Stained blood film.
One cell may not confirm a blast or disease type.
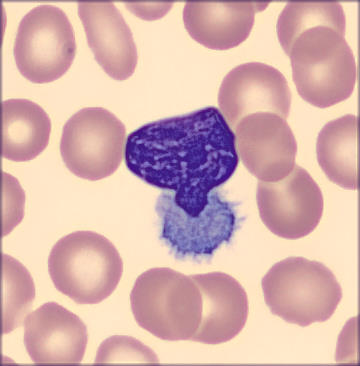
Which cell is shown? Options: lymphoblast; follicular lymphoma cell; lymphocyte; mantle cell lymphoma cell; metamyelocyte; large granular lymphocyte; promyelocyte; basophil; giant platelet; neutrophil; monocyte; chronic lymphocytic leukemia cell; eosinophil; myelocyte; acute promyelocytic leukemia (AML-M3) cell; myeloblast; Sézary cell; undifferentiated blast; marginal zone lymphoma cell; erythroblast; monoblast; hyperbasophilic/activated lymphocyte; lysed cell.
Marginal zone lymphoma cell.